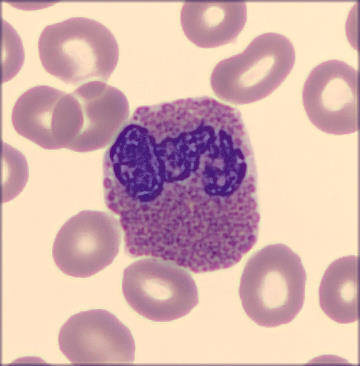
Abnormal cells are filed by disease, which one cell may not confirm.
Blood smear, cell morphology.
Cell type: eosinophil.